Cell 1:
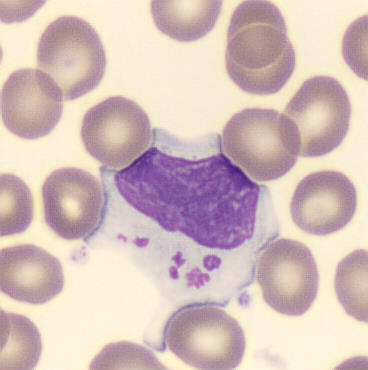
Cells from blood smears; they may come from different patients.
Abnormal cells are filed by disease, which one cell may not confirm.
Large granular lymphocyte.
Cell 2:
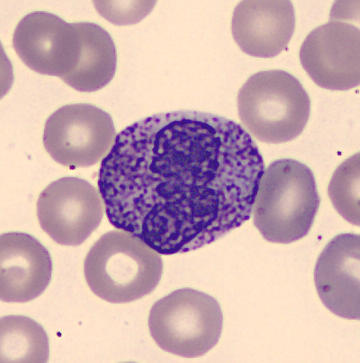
Metamyelocyte.